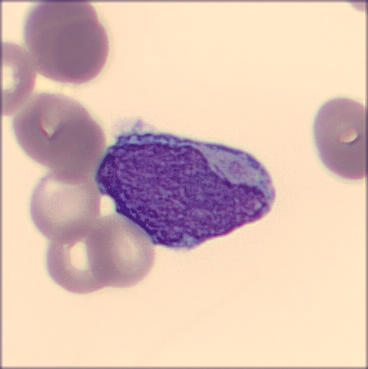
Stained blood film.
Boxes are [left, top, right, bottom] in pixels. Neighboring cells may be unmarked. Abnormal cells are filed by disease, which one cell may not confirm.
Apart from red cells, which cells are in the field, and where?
Myeloblast: [93, 123, 277, 252]